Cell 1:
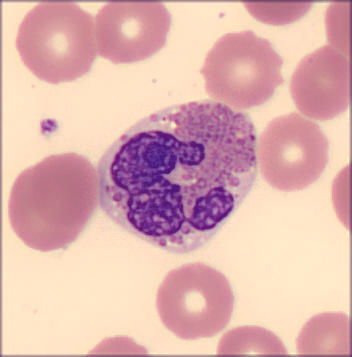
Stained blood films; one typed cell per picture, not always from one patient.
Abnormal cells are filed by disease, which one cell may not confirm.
Eosinophil.
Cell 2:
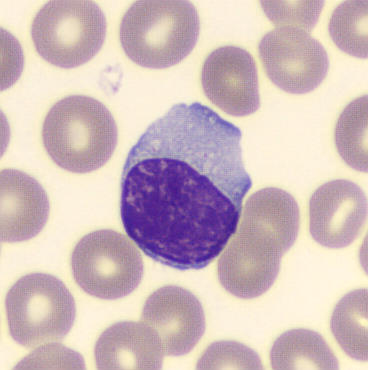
Hyperbasophilic/activated lymphocyte.